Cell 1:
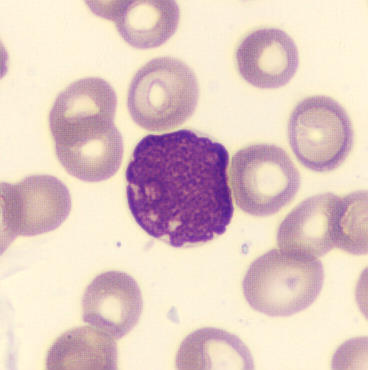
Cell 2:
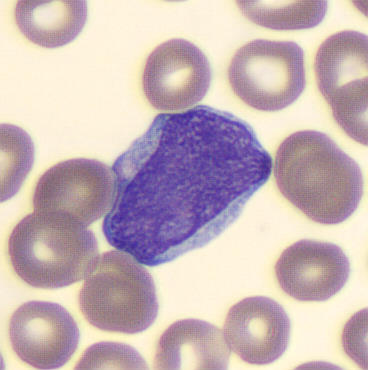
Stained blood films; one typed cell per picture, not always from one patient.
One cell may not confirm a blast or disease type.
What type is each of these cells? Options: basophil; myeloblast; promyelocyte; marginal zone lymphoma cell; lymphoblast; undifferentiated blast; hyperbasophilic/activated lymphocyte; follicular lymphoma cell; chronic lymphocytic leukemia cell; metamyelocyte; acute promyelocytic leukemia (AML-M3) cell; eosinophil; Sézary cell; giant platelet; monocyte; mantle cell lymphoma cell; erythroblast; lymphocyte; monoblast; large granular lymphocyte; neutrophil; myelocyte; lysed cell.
Cell 1: lymphoblast
Cell 2: myeloblast